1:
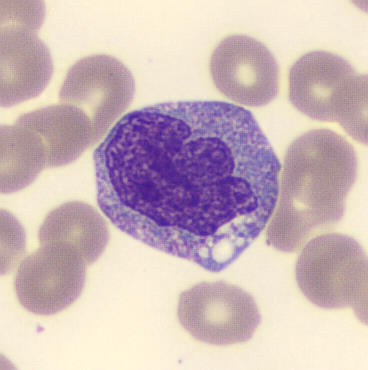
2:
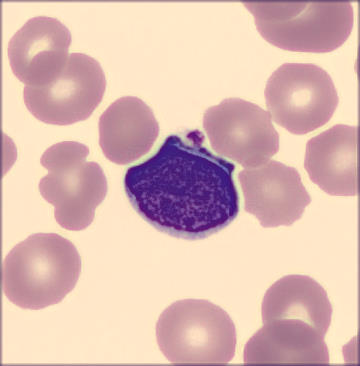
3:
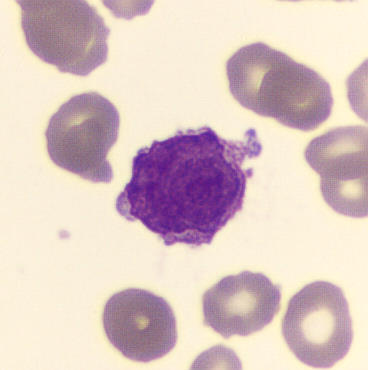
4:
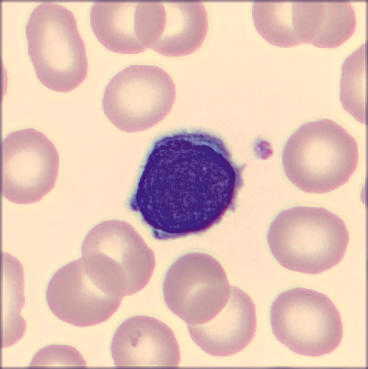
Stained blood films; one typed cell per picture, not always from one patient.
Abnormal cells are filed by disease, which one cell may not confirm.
1: monocyte
2: follicular lymphoma cell
3: acute promyelocytic leukemia (AML-M3) cell
4: Sézary cell